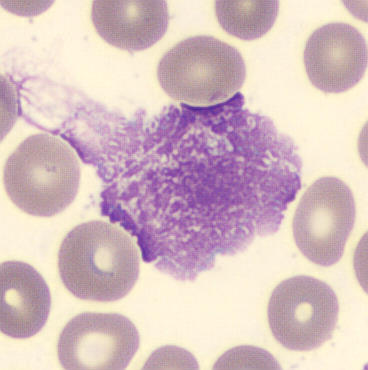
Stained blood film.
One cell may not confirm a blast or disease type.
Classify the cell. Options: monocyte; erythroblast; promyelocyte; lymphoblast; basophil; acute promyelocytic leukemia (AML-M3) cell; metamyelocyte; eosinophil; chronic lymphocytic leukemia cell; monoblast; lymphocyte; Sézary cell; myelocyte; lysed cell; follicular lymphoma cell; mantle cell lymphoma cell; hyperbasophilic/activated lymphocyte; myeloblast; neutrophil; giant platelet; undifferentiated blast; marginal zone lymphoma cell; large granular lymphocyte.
Lysed cell.